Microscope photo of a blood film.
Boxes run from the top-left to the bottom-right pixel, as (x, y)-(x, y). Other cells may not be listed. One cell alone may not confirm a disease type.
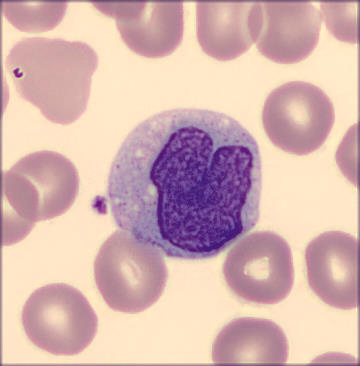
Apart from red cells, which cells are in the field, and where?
Monocyte: (106, 107)-(263, 262)